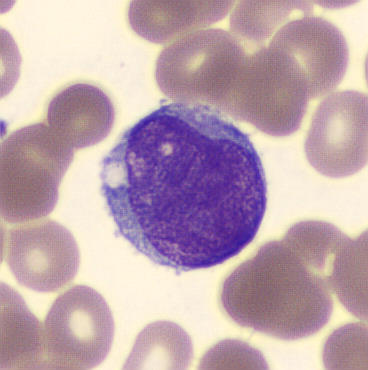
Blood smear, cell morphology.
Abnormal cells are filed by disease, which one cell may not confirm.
Classified as a monoblast.